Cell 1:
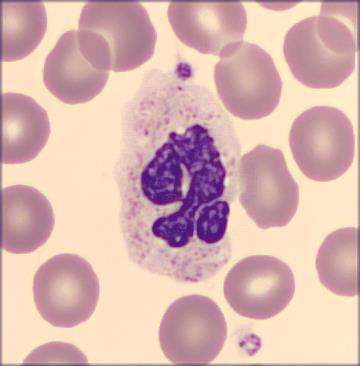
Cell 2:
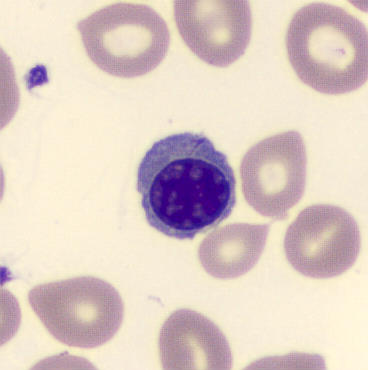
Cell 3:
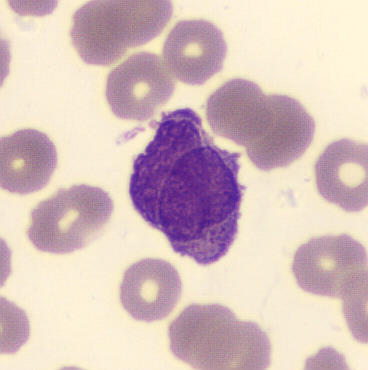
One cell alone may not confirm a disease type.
Stained blood films; one typed cell per picture, not always from one patient.
Cell 1: neutrophil
Cell 2: erythroblast
Cell 3: acute promyelocytic leukemia (AML-M3) cell